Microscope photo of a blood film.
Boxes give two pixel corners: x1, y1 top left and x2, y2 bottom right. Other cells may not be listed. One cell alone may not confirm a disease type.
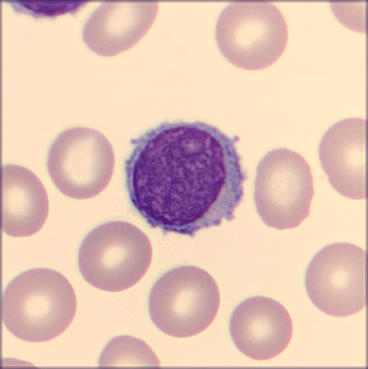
Marginal zone lymphoma cell: x1=123 y1=117 x2=245 y2=238